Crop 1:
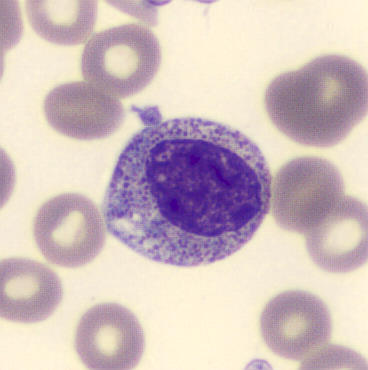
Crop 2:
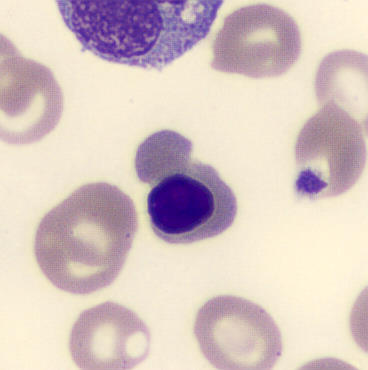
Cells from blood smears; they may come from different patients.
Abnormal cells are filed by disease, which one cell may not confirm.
Crop 1: myelocyte
Crop 2: erythroblast